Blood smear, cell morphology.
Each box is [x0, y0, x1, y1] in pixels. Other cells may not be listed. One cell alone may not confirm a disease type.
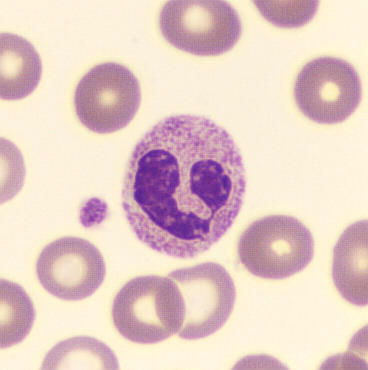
[120, 113, 249, 261]: neutrophil